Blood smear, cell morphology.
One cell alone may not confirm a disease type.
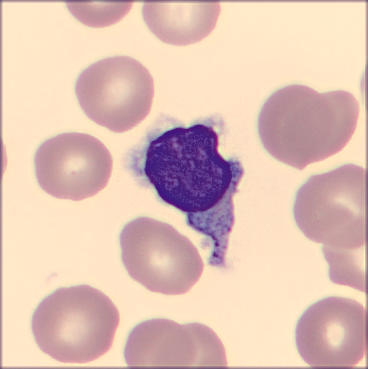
Lymphocyte.